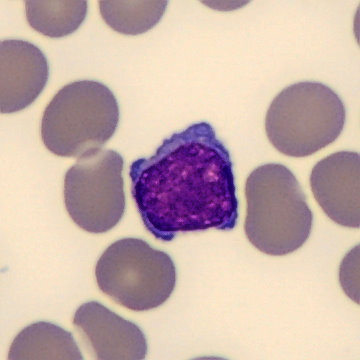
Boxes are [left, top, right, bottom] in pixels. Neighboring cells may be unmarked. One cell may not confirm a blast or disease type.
Stained blood film.
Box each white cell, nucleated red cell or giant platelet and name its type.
Lymphocyte: [127, 118, 241, 241]